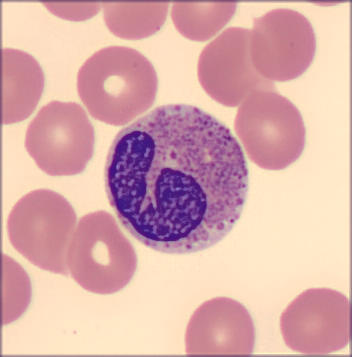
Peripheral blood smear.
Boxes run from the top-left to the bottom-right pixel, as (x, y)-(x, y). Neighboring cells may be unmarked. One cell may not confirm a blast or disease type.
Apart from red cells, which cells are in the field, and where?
Eosinophil: (104, 103)-(250, 256)